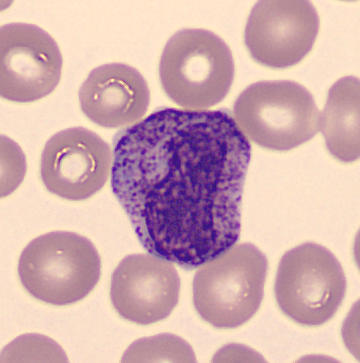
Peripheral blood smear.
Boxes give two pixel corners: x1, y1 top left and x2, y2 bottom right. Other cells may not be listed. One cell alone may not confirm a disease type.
x1=107 y1=104 x2=251 y2=270: myelocyte